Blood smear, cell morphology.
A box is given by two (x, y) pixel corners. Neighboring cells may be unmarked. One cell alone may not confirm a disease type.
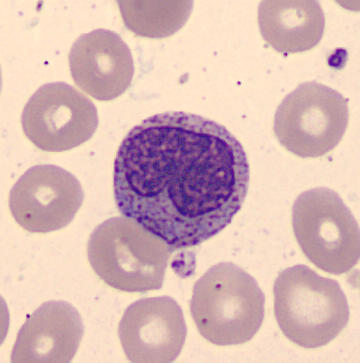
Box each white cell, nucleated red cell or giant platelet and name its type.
Metamyelocyte: (112, 106)-(251, 247)